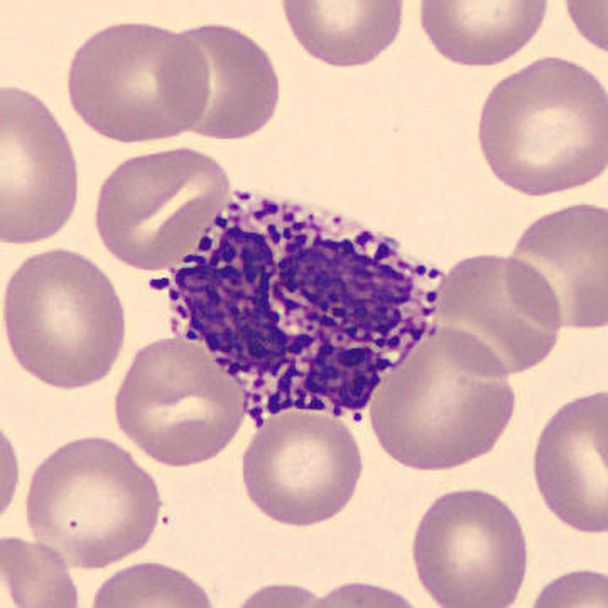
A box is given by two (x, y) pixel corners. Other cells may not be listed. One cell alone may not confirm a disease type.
Peripheral blood smear.
(166, 190)-(437, 428): basophil